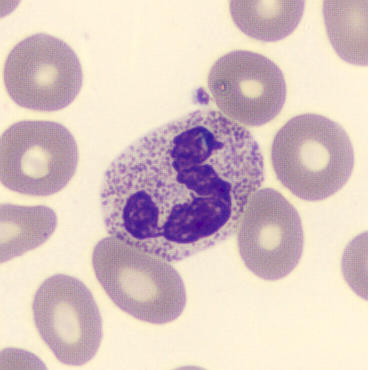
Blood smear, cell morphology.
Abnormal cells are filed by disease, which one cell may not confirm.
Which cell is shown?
Neutrophil.